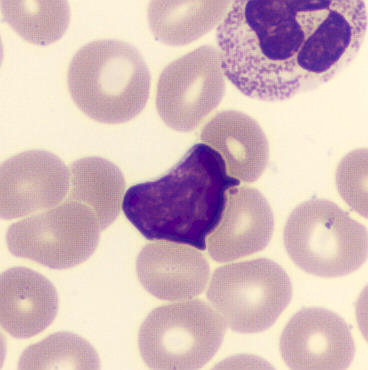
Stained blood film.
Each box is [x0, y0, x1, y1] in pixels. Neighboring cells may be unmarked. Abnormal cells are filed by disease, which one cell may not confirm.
[123, 142, 229, 249]: follicular lymphoma cell
[219, 0, 342, 87]: neutrophil